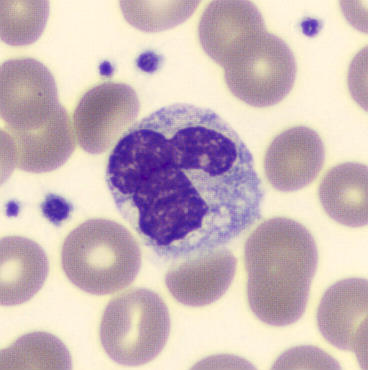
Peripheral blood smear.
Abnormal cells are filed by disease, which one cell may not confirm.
Classified as a monocyte.